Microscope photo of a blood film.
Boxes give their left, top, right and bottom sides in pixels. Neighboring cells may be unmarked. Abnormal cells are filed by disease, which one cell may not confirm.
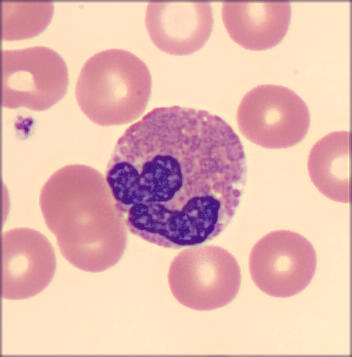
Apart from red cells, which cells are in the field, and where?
Eosinophil: left=105, top=102, right=248, bottom=249